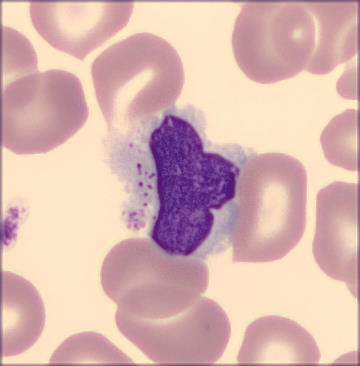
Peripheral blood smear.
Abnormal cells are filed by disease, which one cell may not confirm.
Large granular lymphocyte.